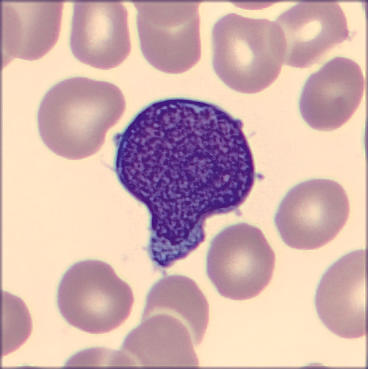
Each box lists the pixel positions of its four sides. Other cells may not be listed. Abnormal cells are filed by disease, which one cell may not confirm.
Stained blood film.
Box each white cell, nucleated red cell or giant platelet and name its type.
Myeloblast: left=112, top=95, right=255, bottom=267